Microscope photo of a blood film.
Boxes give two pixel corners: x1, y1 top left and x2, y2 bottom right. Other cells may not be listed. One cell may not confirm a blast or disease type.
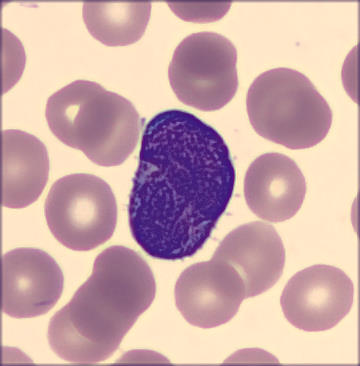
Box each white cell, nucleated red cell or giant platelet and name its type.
Acute promyelocytic leukemia (AML-M3) cell: x1=125 y1=108 x2=237 y2=260